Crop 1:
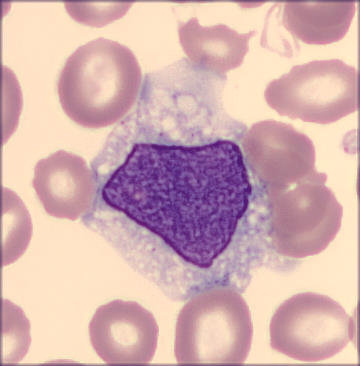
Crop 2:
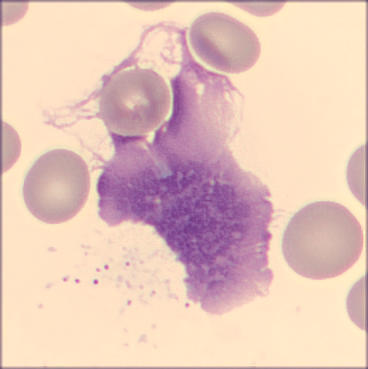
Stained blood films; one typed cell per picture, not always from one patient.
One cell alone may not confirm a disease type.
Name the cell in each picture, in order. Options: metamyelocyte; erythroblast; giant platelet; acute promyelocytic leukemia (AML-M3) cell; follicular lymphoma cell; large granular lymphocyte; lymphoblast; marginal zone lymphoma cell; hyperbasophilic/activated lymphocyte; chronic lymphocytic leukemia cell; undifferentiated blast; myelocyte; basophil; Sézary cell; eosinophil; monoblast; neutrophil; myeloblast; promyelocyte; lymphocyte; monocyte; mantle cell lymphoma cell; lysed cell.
Crop 1: monocyte
Crop 2: lysed cell